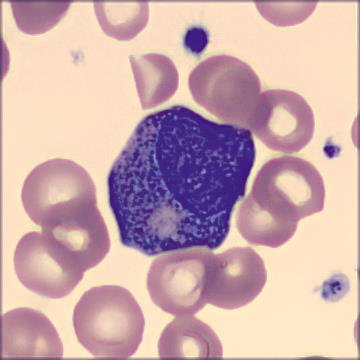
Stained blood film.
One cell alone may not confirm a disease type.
Cell type: promyelocyte.